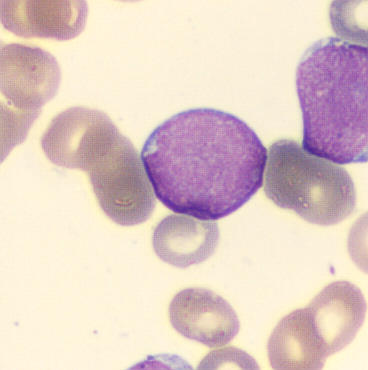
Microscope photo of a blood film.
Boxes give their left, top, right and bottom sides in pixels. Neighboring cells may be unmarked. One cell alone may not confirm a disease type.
left=140, top=103, right=267, bottom=221: lymphoblast
left=292, top=33, right=368, bottom=165: lymphoblast